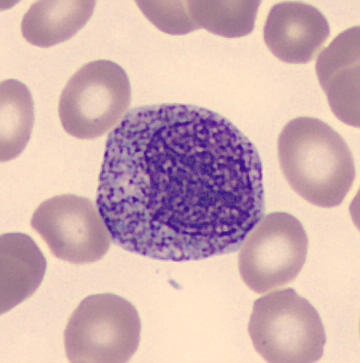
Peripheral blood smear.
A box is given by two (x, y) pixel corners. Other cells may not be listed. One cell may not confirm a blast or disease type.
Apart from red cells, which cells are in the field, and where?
Promyelocyte: (92, 100)-(267, 264)